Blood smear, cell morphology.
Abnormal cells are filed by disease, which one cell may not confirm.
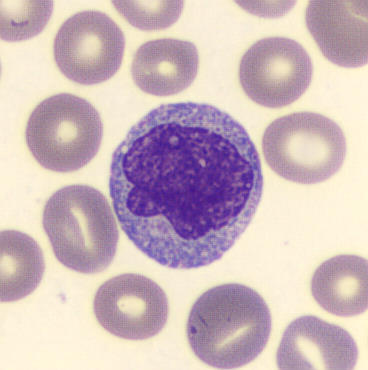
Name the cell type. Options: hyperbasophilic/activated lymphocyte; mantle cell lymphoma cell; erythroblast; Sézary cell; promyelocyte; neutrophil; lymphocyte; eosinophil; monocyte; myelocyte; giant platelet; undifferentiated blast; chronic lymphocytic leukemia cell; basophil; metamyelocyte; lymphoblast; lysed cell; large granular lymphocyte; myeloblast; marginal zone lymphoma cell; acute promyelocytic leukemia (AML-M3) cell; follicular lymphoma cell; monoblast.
This is a monocyte.